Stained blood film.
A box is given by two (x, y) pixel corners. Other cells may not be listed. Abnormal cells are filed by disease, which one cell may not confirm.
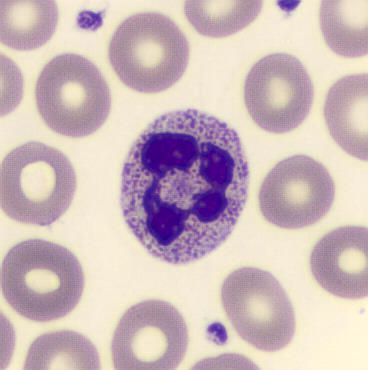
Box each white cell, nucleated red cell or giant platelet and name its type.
Neutrophil: (115, 107)-(255, 267)